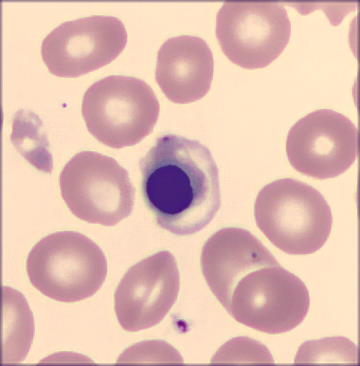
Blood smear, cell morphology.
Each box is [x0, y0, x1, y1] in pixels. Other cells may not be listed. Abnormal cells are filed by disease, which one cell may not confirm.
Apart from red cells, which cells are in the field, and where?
Erythroblast: [140, 133, 219, 236]